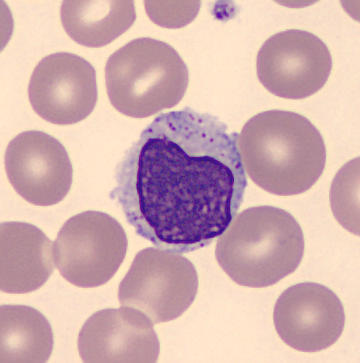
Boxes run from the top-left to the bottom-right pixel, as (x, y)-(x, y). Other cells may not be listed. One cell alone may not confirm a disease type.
Blood smear, cell morphology.
Large granular lymphocyte: (114, 104)-(247, 254)